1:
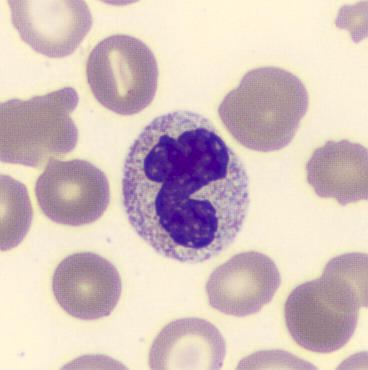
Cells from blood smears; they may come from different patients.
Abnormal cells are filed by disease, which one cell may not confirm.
Neutrophil.
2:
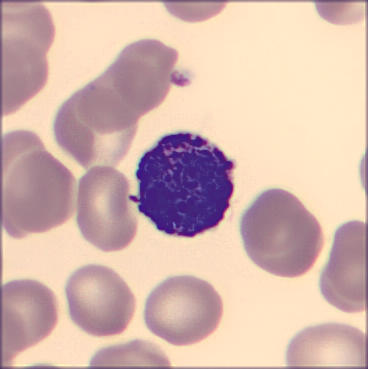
Basophil.
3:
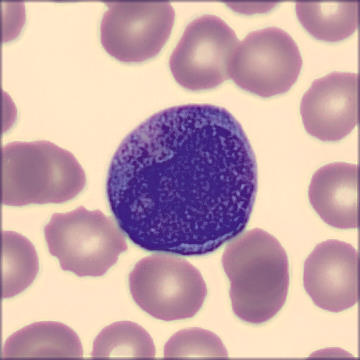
Acute promyelocytic leukemia (AML-M3) cell.
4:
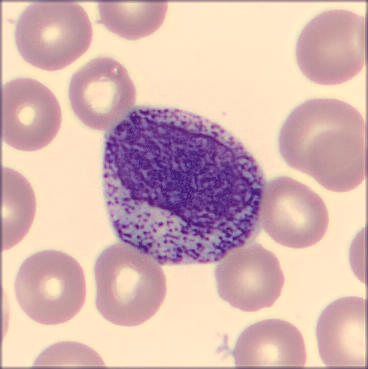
Myelocyte.